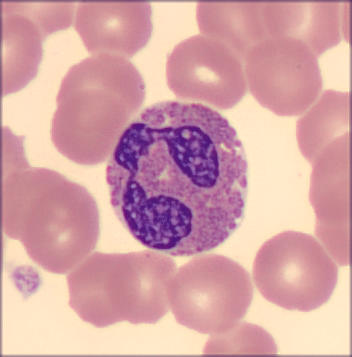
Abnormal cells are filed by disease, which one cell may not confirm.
Blood smear, cell morphology.
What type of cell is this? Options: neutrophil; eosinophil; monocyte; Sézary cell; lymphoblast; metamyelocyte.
Eosinophil.